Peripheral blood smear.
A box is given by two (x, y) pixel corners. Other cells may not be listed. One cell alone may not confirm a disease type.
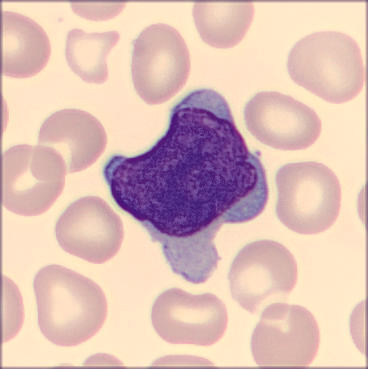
Sézary cell: (105, 88)-(267, 285)